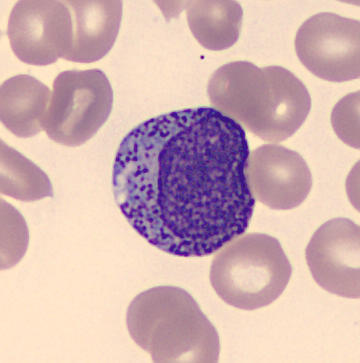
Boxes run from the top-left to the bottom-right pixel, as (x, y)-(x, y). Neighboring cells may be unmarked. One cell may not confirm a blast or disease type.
Stained blood film.
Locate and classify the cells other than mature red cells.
Promyelocyte: (109, 105)-(256, 259)